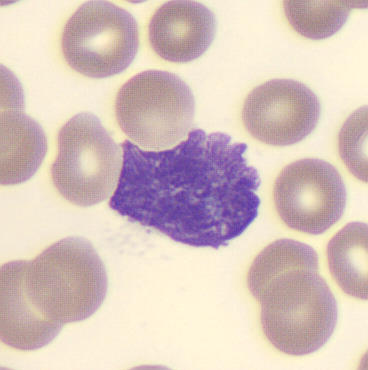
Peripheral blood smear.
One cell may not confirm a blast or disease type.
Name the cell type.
Lysed cell.